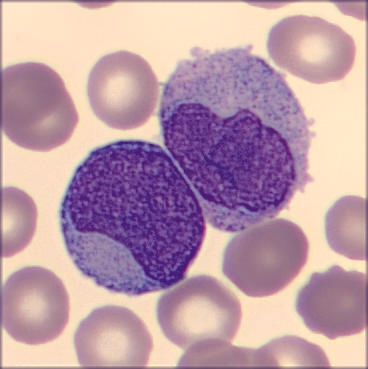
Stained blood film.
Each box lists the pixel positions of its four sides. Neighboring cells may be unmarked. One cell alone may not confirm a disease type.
left=56, top=138, right=207, bottom=295: monocyte
left=156, top=36, right=333, bottom=220: monocyte